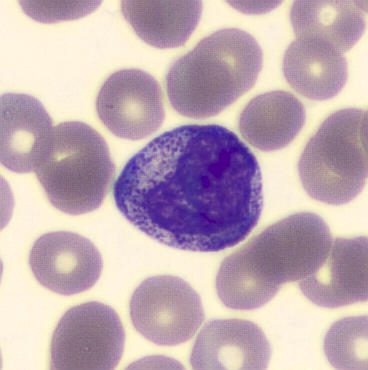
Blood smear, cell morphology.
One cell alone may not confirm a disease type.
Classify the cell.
Myelocyte.